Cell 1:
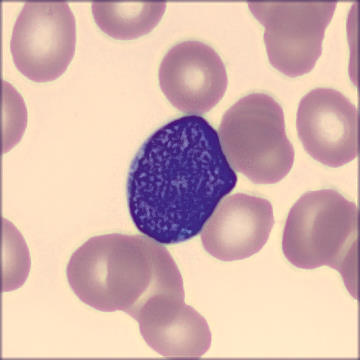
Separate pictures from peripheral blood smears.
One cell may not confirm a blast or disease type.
Undifferentiated blast.
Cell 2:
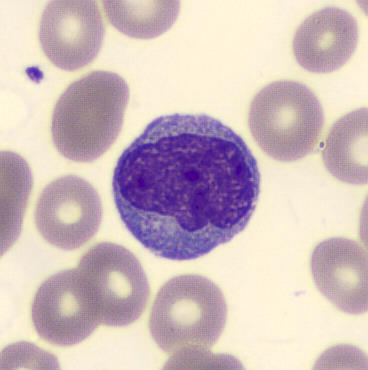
Monocyte.